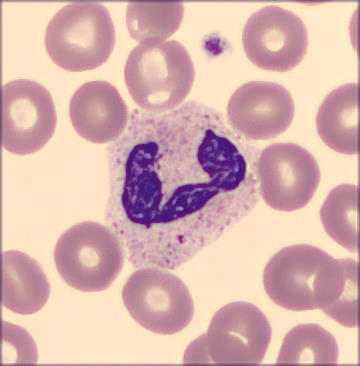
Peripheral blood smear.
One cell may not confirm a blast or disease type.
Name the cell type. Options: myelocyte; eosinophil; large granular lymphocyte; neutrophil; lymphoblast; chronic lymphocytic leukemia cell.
This is a neutrophil.